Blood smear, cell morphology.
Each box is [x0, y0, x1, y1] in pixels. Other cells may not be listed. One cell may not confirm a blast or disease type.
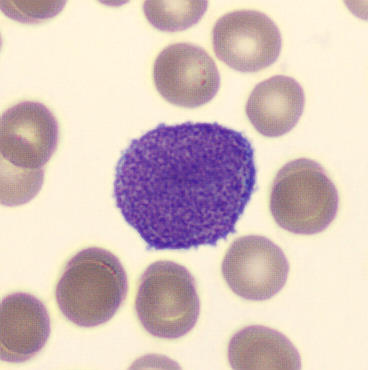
[110, 117, 261, 254]: acute promyelocytic leukemia (AML-M3) cell